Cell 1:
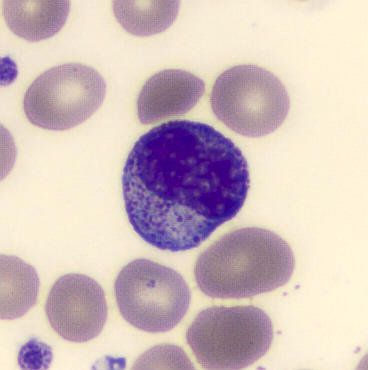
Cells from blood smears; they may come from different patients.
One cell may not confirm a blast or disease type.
Metamyelocyte.
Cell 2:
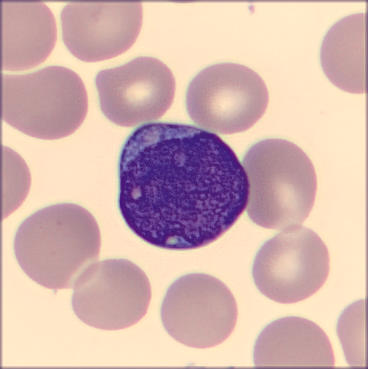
Undifferentiated blast.
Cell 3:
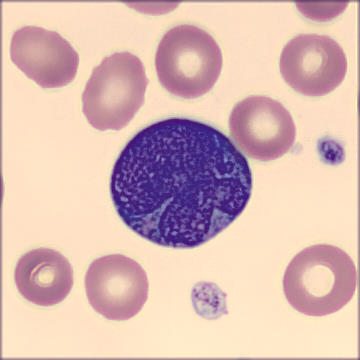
Acute promyelocytic leukemia (AML-M3) cell.